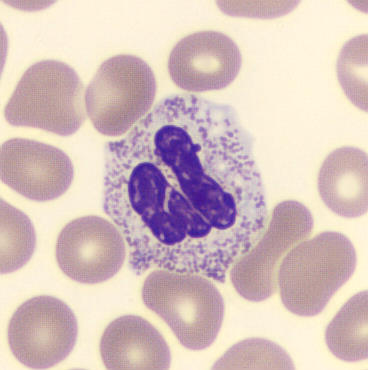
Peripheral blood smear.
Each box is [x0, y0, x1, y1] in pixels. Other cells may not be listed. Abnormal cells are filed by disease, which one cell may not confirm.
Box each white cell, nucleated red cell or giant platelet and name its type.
Neutrophil: [98, 89, 266, 291]